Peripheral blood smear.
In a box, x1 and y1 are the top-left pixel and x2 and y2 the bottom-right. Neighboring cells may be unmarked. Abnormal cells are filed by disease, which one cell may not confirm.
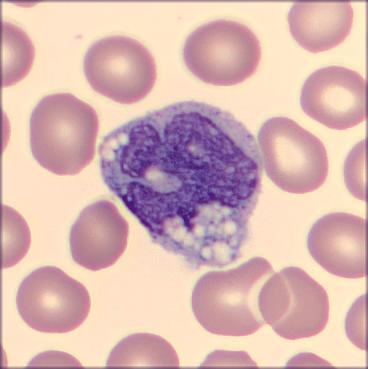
Monocyte: x1=98 y1=99 x2=263 y2=275